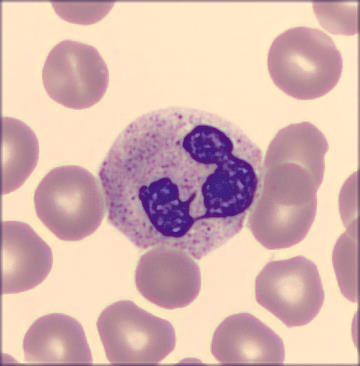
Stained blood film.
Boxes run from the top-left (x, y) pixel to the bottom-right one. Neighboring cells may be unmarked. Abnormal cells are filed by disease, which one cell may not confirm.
Neutrophil: (99, 103) to (263, 260)